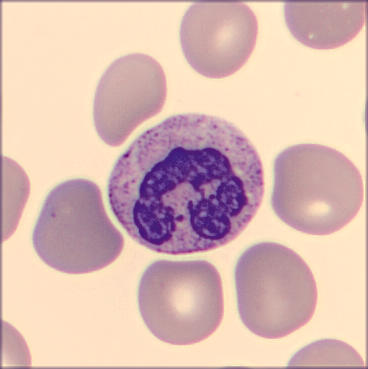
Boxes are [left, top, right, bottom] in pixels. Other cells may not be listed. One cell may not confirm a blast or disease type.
Blood smear, cell morphology.
[107, 111, 265, 257]: neutrophil